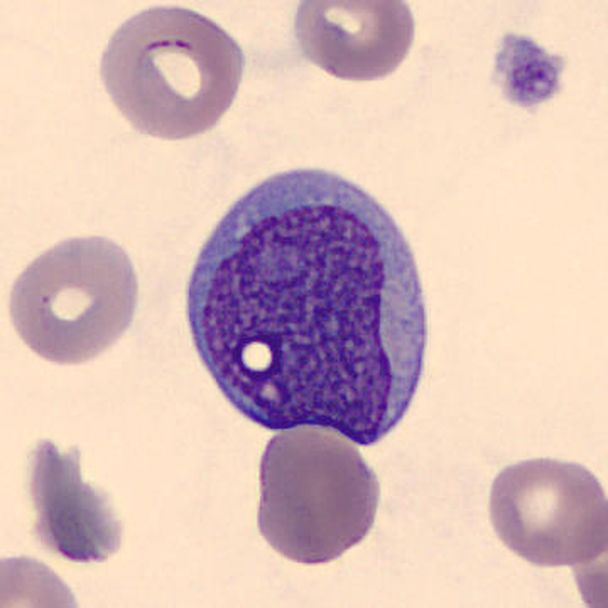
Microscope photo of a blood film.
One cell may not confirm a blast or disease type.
Cell type: myeloblast.